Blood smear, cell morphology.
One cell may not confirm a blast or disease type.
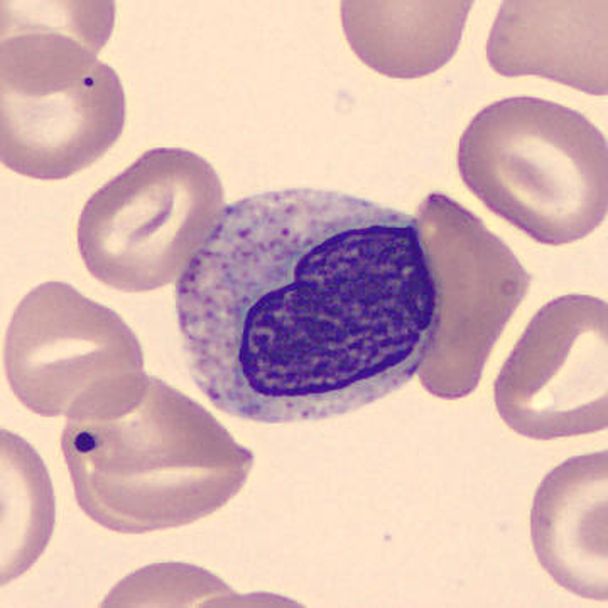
Metamyelocyte.